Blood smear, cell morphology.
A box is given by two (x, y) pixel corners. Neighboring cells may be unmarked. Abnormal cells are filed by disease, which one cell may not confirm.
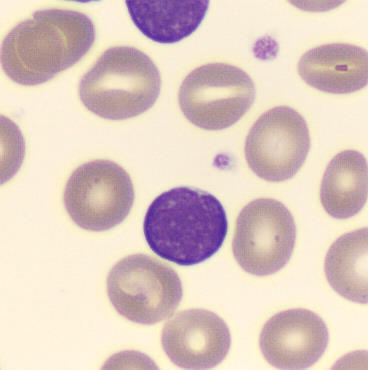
Follicular lymphoma cell: (139, 182)-(230, 266)